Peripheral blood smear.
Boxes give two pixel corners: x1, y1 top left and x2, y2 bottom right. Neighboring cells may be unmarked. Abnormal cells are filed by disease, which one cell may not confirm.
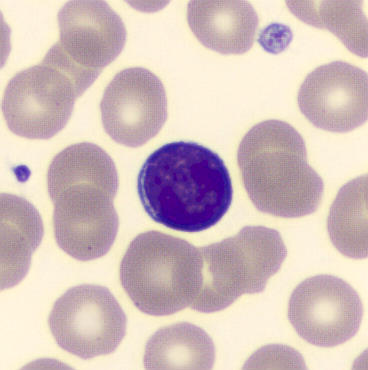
Chronic lymphocytic leukemia cell: x1=136 y1=137 x2=235 y2=233